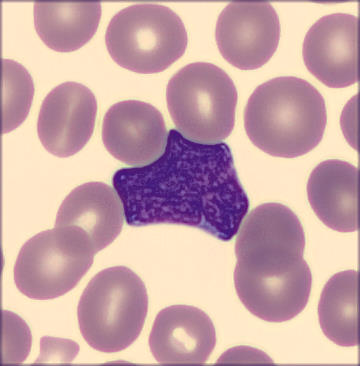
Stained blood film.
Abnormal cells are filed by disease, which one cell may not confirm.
Follicular lymphoma cell.